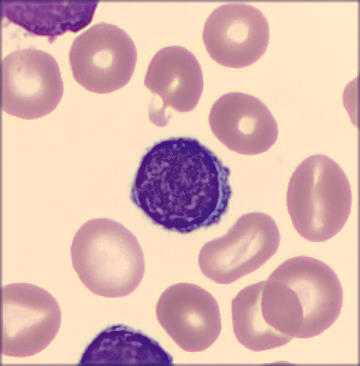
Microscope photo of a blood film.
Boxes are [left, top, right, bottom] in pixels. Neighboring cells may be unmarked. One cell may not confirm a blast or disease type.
[129, 134, 233, 236]: chronic lymphocytic leukemia cell